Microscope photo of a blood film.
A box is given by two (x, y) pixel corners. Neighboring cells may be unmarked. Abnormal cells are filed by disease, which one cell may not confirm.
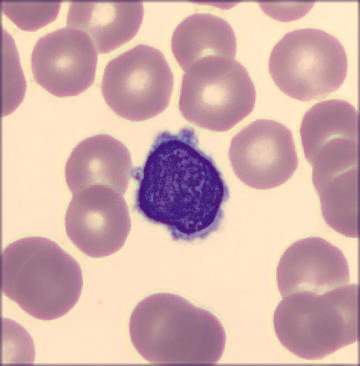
(133, 125)-(228, 243): lymphocyte